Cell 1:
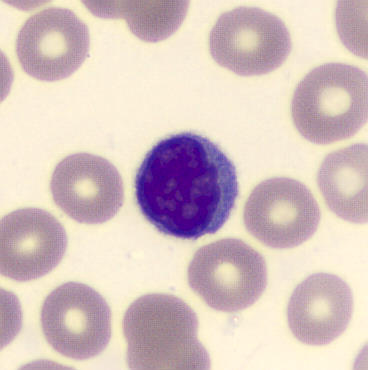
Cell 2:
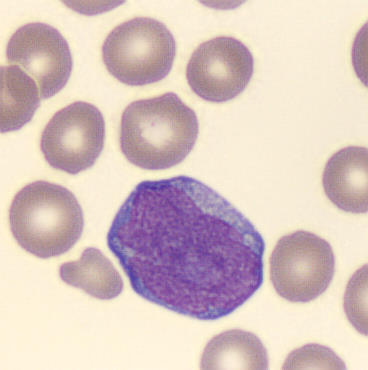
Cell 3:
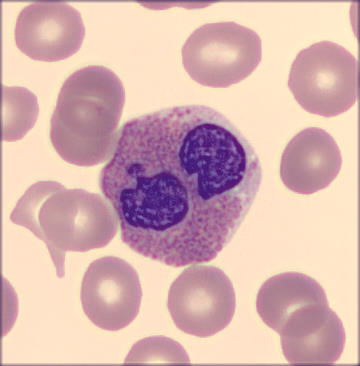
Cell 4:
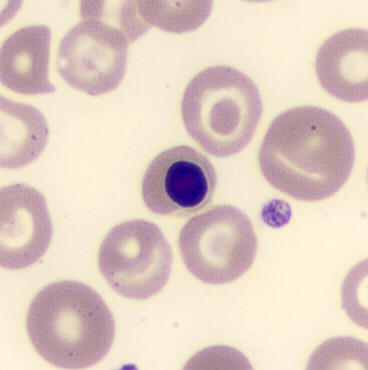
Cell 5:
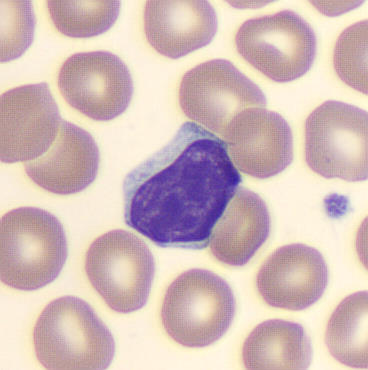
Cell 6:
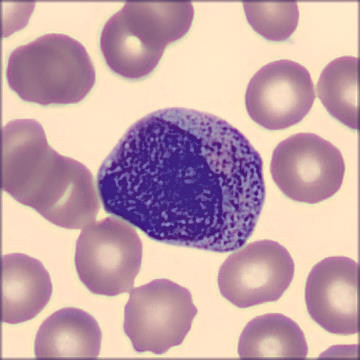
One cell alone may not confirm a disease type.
Cells from blood smears; they may come from different patients.
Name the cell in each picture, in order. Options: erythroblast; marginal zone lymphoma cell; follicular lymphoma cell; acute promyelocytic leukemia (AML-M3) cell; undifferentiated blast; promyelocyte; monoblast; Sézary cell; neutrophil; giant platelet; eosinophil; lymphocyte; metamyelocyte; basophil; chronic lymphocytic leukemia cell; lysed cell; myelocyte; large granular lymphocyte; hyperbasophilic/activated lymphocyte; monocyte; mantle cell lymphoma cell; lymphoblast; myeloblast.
Cell 1: lymphocyte
Cell 2: undifferentiated blast
Cell 3: eosinophil
Cell 4: erythroblast
Cell 5: chronic lymphocytic leukemia cell
Cell 6: acute promyelocytic leukemia (AML-M3) cell